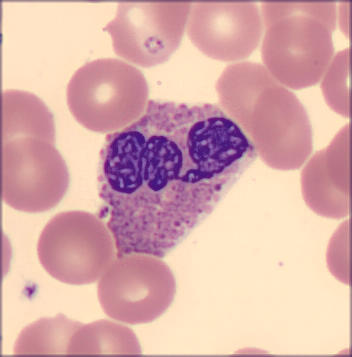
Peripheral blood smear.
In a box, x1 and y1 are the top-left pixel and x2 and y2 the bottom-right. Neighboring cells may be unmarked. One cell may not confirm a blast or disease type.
x1=94 y1=95 x2=253 y2=257: eosinophil